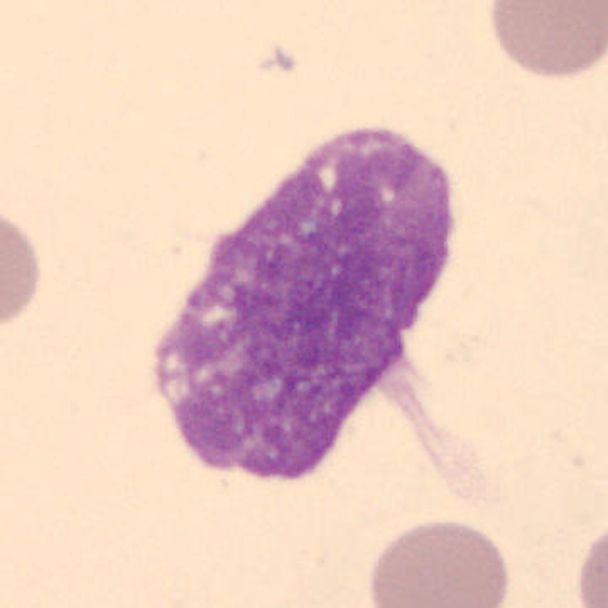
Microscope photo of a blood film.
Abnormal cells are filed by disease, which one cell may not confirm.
Lysed cell.